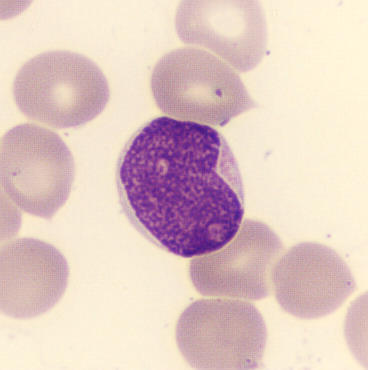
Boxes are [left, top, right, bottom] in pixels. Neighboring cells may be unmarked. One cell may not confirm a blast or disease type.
Peripheral blood smear.
Myeloblast: [113, 114, 247, 260]